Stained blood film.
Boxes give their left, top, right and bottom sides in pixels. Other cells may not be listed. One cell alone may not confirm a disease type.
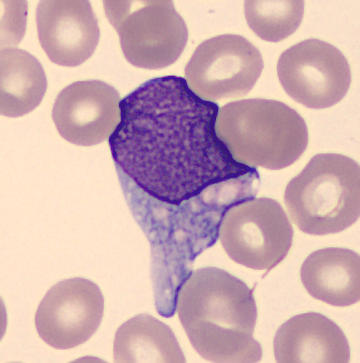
Myeloblast: left=106, top=72, right=258, bottom=317